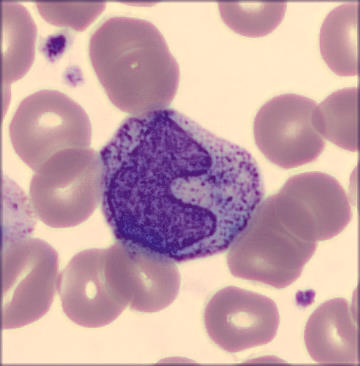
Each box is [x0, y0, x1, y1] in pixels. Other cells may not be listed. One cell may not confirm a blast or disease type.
Microscope photo of a blood film.
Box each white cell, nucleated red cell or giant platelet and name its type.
Metamyelocyte: [96, 106, 261, 263]